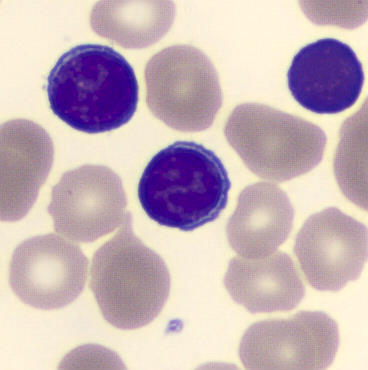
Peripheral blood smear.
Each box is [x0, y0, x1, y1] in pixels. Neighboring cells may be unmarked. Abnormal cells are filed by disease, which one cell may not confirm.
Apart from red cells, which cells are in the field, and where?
3 cells are marked: chronic lymphocytic leukemia cell (3).
Chronic lymphocytic leukemia cell: [45, 41, 139, 133]
Chronic lymphocytic leukemia cell: [136, 137, 233, 232]
Chronic lymphocytic leukemia cell: [284, 35, 365, 115]